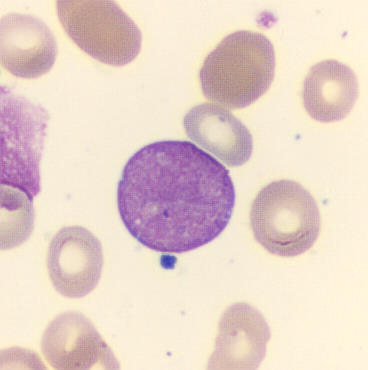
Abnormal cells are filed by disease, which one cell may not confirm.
Blood smear, cell morphology.
Lymphoblast.